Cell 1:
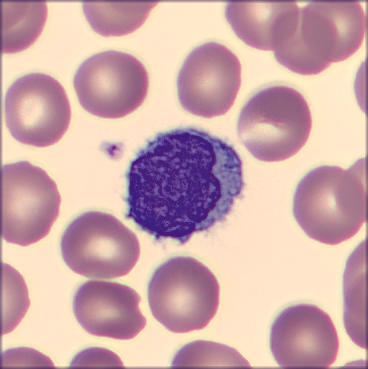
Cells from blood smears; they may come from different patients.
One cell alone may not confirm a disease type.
Lymphocyte.
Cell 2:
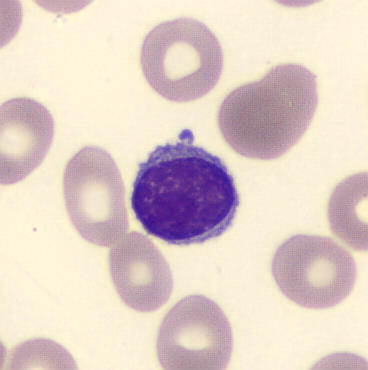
Lymphocyte.